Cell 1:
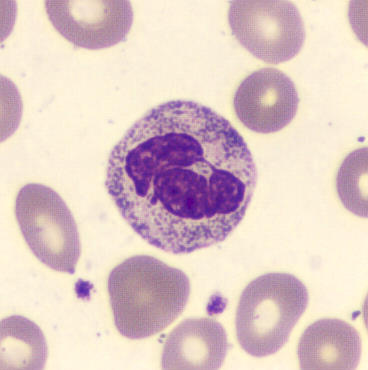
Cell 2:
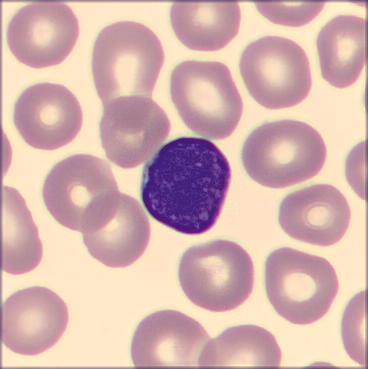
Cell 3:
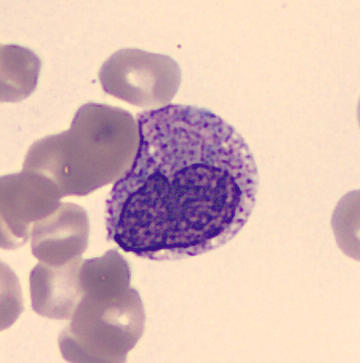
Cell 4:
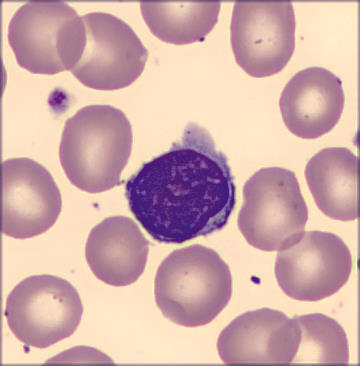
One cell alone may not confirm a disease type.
Stained blood films; one typed cell per picture, not always from one patient.
Cell 1: neutrophil
Cell 2: follicular lymphoma cell
Cell 3: metamyelocyte
Cell 4: large granular lymphocyte